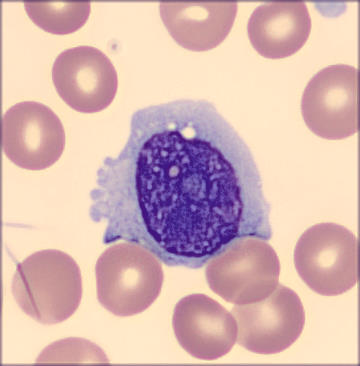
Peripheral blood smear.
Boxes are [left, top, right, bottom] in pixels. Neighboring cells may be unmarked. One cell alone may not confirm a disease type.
Marginal zone lymphoma cell: [88, 99, 269, 271]